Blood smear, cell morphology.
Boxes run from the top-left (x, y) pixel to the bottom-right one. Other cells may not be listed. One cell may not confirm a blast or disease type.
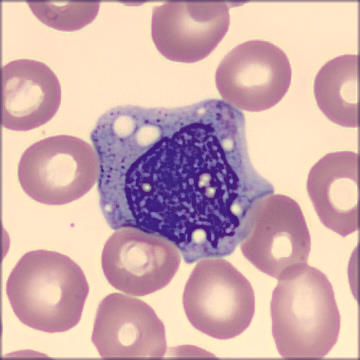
Monocyte: (90, 97) to (272, 264)